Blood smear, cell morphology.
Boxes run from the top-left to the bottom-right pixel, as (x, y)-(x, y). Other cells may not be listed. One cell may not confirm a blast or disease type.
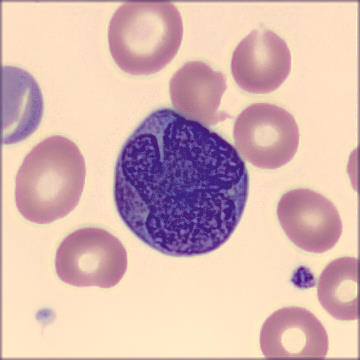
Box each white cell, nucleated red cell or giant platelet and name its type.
Acute promyelocytic leukemia (AML-M3) cell: (111, 106)-(251, 258)